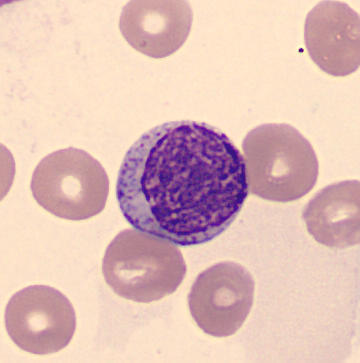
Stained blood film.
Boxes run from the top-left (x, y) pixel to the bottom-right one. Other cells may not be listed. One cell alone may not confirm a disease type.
Myelocyte: (113, 117) to (251, 248)